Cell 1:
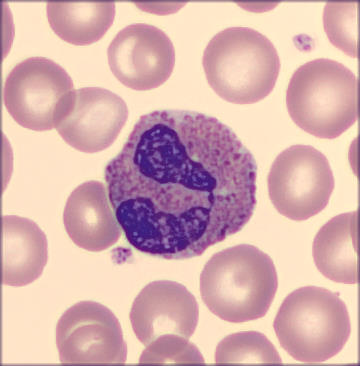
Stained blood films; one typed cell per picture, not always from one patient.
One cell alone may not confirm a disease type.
Eosinophil.
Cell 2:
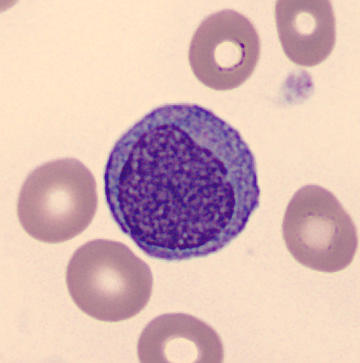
Monoblast.